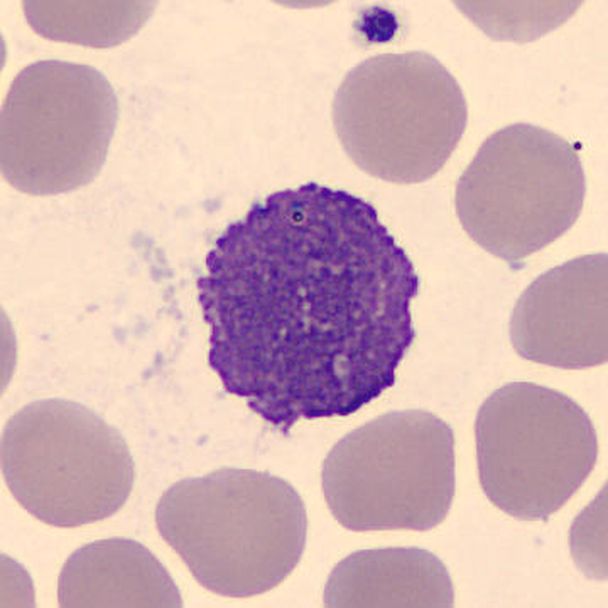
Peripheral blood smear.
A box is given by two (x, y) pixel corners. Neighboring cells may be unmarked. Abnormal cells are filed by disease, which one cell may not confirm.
Lysed cell: (198, 179)-(423, 430)